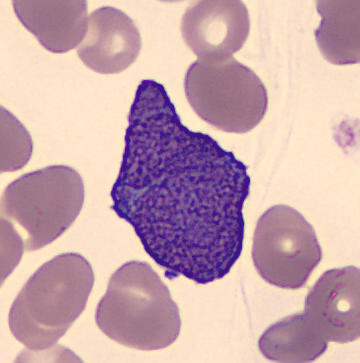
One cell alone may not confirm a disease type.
Stained blood film.
This is an acute promyelocytic leukemia (AML-M3) cell.